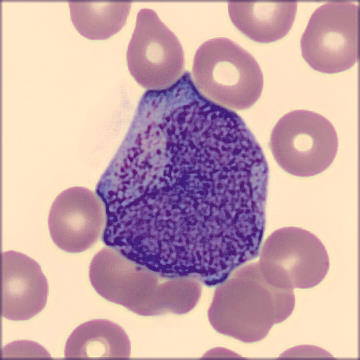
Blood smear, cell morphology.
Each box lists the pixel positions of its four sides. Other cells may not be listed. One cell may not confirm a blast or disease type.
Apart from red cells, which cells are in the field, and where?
Acute promyelocytic leukemia (AML-M3) cell: left=94, top=71, right=270, bottom=285